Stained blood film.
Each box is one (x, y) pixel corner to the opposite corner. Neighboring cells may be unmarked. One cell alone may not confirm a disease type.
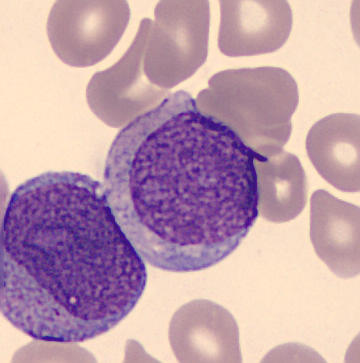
(0, 171) to (147, 343): monoblast
(101, 90) to (260, 274): monoblast